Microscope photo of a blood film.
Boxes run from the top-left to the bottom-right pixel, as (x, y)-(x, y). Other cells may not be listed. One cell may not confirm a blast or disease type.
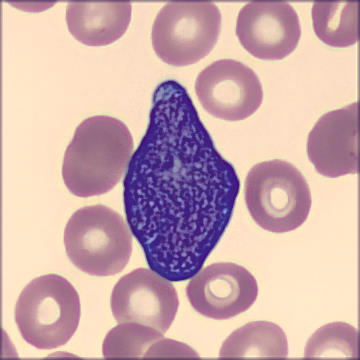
(123, 80)-(241, 284): undifferentiated blast